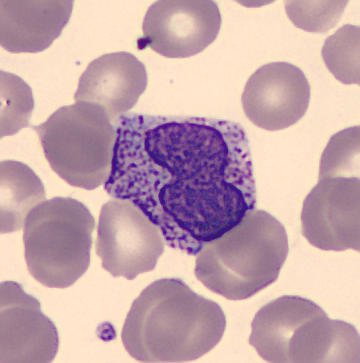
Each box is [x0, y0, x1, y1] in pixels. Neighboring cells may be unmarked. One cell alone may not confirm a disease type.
Peripheral blood smear.
[103, 112, 256, 255]: metamyelocyte